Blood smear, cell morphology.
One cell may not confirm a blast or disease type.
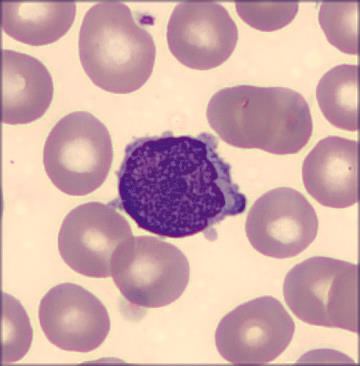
This is a Sézary cell.